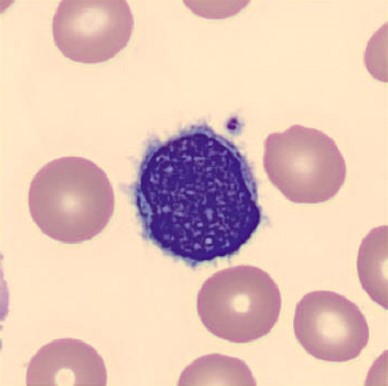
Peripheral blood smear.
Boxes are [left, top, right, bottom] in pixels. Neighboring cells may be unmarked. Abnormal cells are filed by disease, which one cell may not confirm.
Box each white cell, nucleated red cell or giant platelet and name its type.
Mantle cell lymphoma cell: [132, 121, 263, 270]